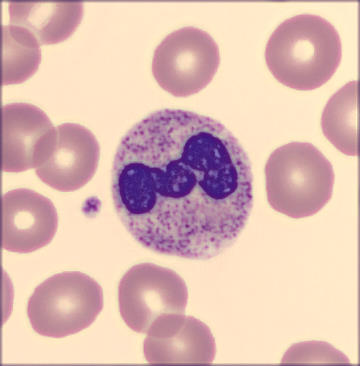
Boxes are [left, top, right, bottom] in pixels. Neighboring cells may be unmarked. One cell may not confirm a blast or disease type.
Blood smear, cell morphology.
Neutrophil: [109, 106, 255, 261]